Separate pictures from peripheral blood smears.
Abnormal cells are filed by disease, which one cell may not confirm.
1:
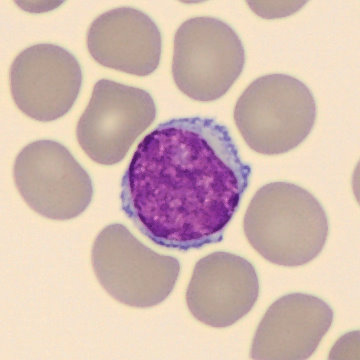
Chronic lymphocytic leukemia cell.
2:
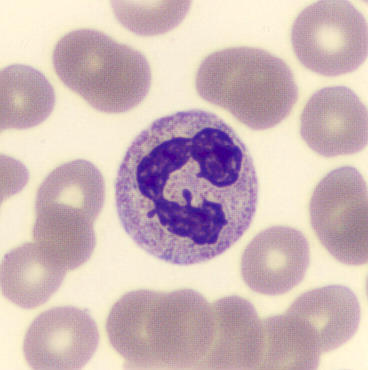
Neutrophil.